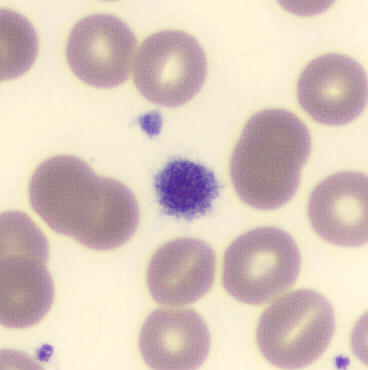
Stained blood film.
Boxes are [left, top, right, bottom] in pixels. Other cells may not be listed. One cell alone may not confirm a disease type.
[151, 156, 221, 222]: giant platelet